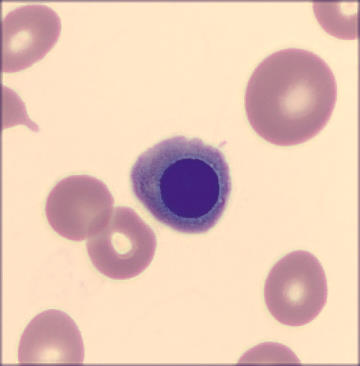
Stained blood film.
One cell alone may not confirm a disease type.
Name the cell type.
The cell is an erythroblast.